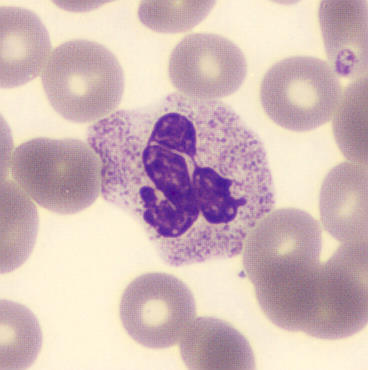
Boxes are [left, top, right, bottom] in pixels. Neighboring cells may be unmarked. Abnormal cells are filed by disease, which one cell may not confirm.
Blood smear, cell morphology.
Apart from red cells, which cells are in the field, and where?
Neutrophil: [88, 88, 276, 269]